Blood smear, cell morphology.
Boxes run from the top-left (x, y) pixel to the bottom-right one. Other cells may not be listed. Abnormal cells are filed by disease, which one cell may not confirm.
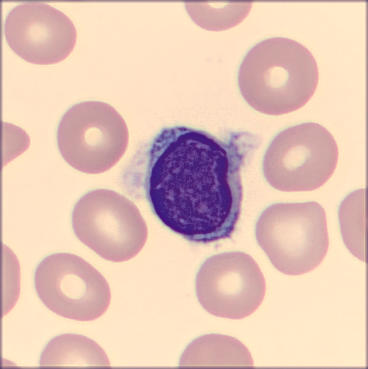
(135, 123) to (245, 246): marginal zone lymphoma cell